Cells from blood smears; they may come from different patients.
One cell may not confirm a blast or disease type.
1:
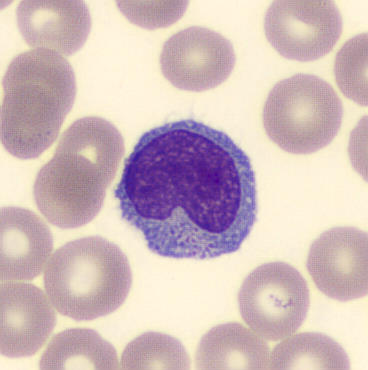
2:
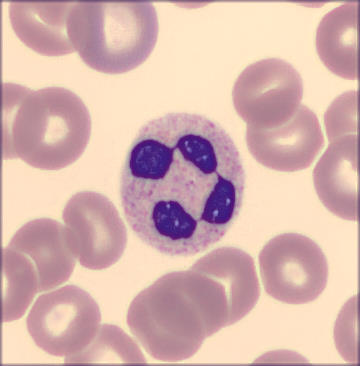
1: hyperbasophilic/activated lymphocyte
2: neutrophil